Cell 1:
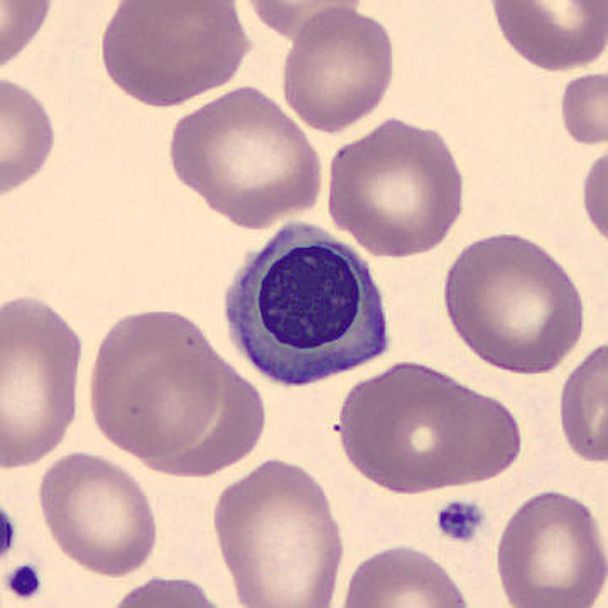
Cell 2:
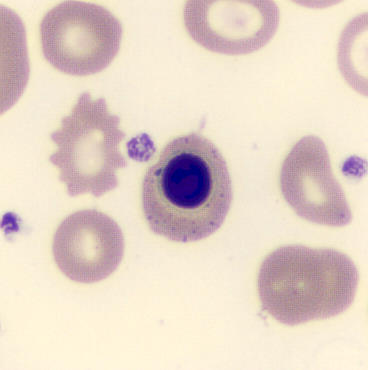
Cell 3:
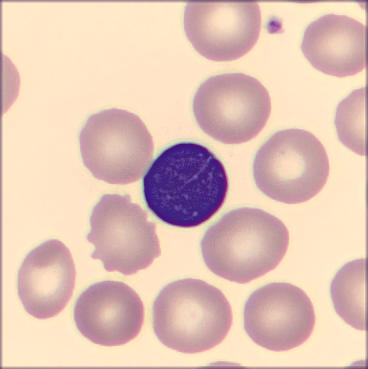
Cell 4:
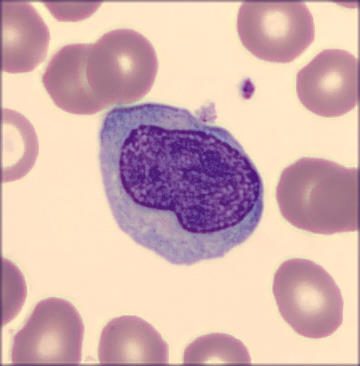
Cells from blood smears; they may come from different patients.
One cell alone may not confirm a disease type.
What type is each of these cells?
Cell 1: erythroblast
Cell 2: erythroblast
Cell 3: follicular lymphoma cell
Cell 4: hyperbasophilic/activated lymphocyte